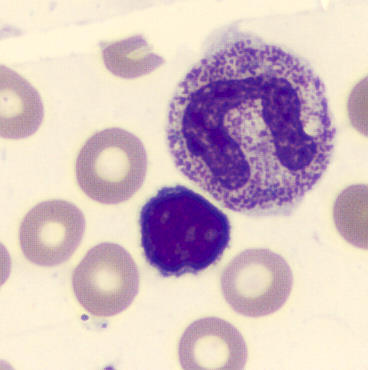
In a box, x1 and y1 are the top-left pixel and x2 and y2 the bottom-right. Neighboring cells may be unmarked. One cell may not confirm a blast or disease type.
Blood smear, cell morphology.
x1=136 y1=182 x2=233 y2=278: lymphocyte
x1=163 y1=28 x2=338 y2=220: neutrophil